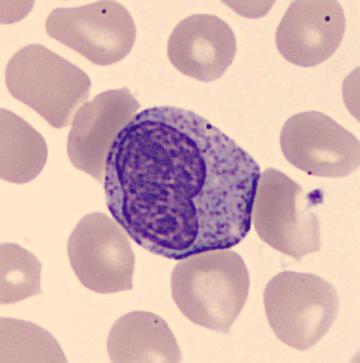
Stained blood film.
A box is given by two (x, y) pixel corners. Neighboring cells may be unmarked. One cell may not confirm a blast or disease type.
Myelocyte: (101, 104)-(260, 261)